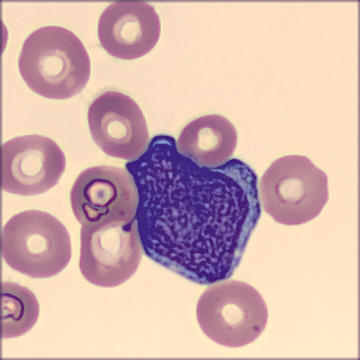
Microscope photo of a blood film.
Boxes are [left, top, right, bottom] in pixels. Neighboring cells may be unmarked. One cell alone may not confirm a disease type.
[123, 132, 262, 287]: undifferentiated blast